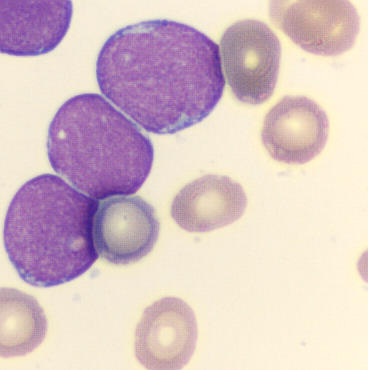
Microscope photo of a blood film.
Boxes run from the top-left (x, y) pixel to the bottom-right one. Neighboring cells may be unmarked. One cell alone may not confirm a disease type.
Lymphoblast: (2, 173) to (102, 287)
Lymphoblast: (44, 92) to (154, 198)
Lymphoblast: (93, 15) to (225, 138)
3 cells are marked: lymphoblast (3).